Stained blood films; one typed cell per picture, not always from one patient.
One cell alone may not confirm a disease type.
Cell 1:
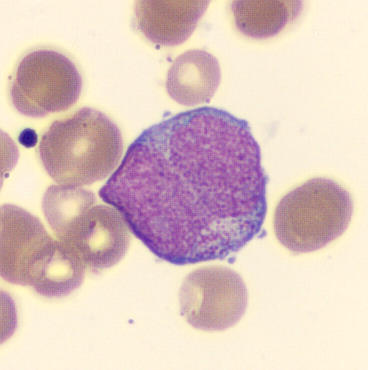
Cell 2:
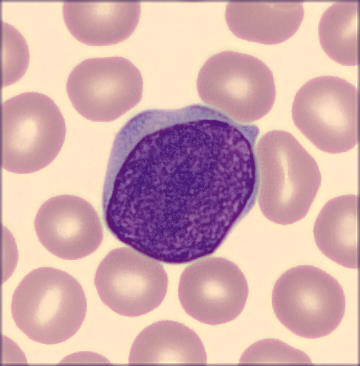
Cell 1: acute promyelocytic leukemia (AML-M3) cell
Cell 2: Sézary cell